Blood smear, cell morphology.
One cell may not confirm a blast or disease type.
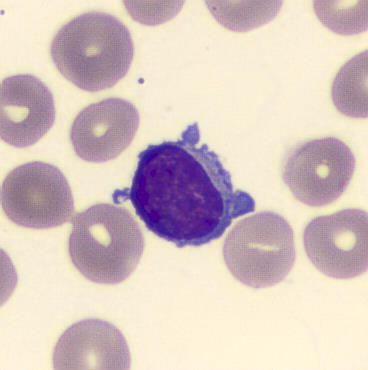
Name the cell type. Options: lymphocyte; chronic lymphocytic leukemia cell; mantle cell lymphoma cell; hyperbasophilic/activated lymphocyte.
Lymphocyte.